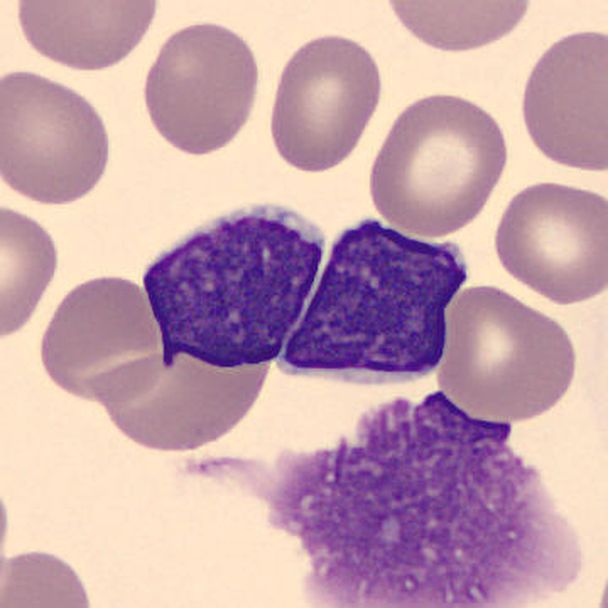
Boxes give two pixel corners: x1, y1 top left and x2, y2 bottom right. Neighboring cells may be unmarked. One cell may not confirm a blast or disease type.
Stained blood film.
3 cells are marked: chronic lymphocytic leukemia cell (3).
x1=141 y1=200 x2=326 y2=368: chronic lymphocytic leukemia cell
x1=276 y1=432 x2=556 y2=608: chronic lymphocytic leukemia cell
x1=283 y1=215 x2=469 y2=389: chronic lymphocytic leukemia cell